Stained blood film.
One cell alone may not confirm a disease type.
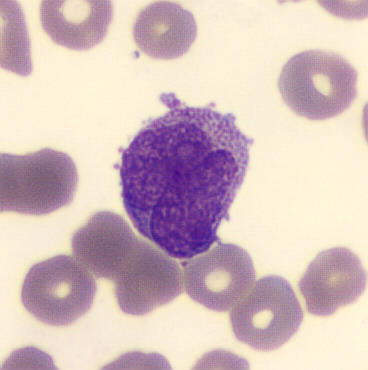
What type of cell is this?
The cell is an acute promyelocytic leukemia (AML-M3) cell.